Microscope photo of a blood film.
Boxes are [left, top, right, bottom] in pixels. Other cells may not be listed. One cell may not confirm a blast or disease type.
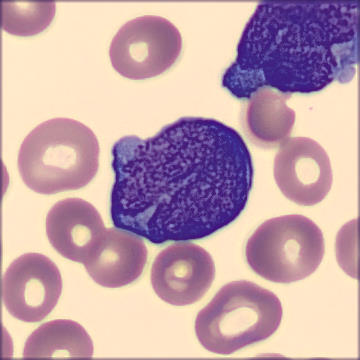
Acute promyelocytic leukemia (AML-M3) cell: [108, 115, 257, 244]
Acute promyelocytic leukemia (AML-M3) cell: [222, 0, 350, 101]